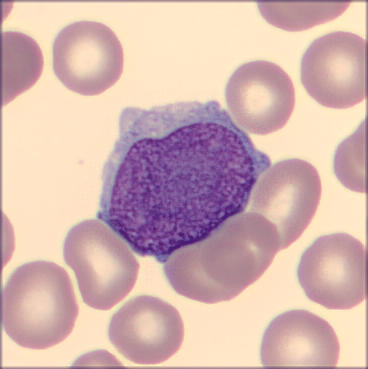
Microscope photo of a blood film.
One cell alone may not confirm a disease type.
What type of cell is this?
The cell is a monoblast.